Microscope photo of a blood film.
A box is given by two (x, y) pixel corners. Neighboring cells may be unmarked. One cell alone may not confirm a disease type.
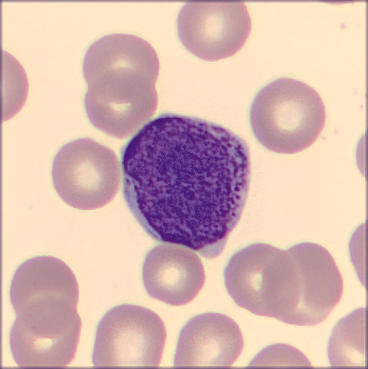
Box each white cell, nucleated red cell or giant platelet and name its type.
Myeloblast: (119, 109)-(252, 258)